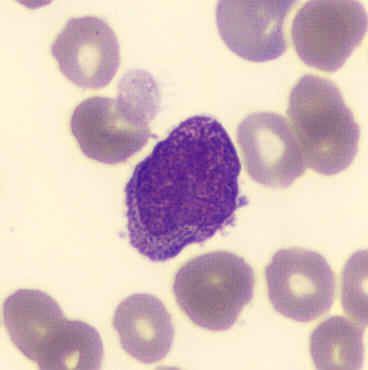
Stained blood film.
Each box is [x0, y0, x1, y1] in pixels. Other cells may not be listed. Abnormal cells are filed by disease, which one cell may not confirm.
[123, 114, 242, 263]: acute promyelocytic leukemia (AML-M3) cell